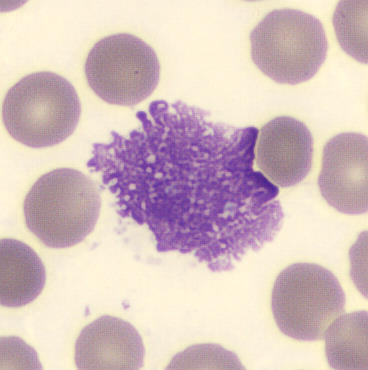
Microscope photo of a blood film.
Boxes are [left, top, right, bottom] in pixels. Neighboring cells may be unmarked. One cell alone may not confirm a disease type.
Lysed cell: [84, 96, 286, 276]